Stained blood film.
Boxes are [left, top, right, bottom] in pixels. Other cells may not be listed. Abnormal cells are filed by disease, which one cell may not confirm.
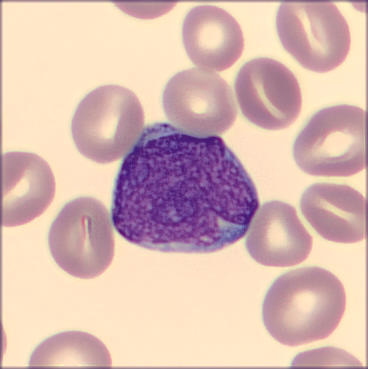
Lymphoblast: [107, 121, 260, 257]